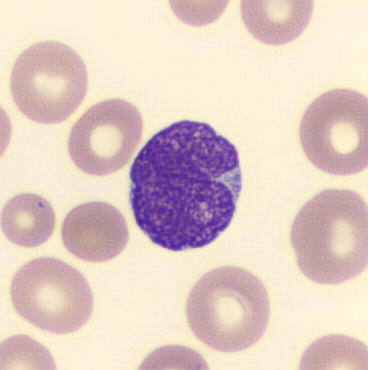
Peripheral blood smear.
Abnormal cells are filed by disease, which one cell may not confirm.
Classified as a mantle cell lymphoma cell.